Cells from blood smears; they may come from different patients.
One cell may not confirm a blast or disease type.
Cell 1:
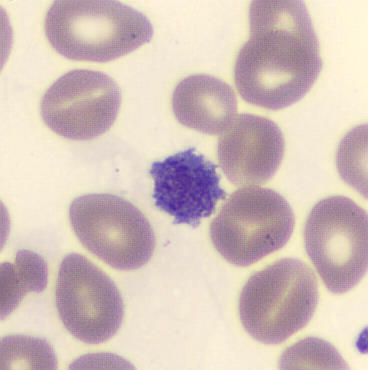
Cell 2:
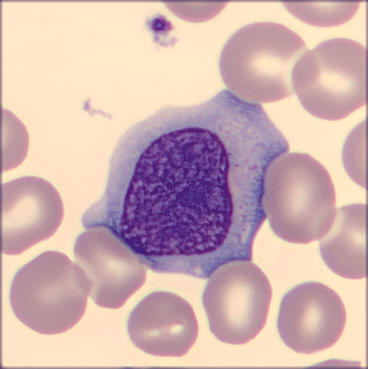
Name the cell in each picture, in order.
Cell 1: giant platelet
Cell 2: hyperbasophilic/activated lymphocyte